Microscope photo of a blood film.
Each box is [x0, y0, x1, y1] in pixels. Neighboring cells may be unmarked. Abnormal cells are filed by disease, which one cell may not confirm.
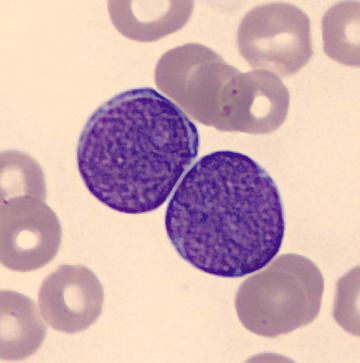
Myeloblast: [75, 86, 198, 216]
Myeloblast: [162, 148, 287, 279]